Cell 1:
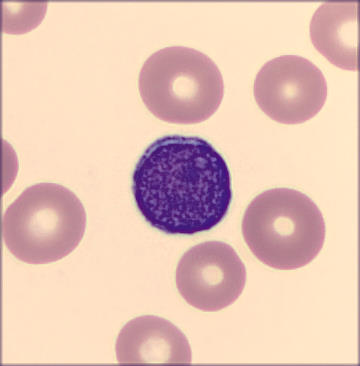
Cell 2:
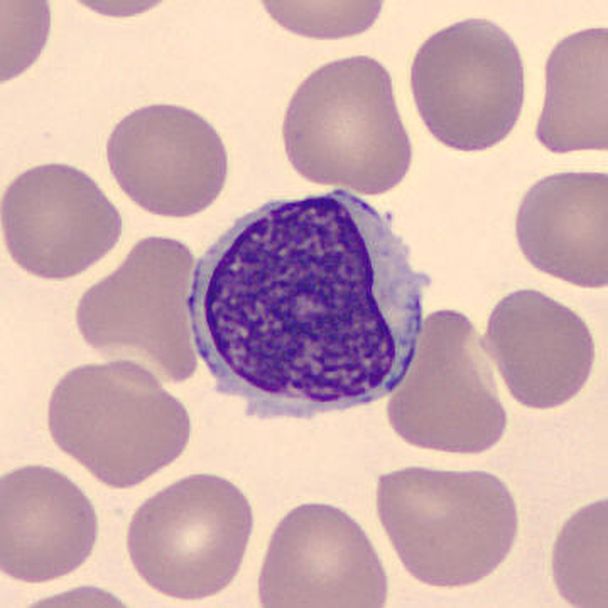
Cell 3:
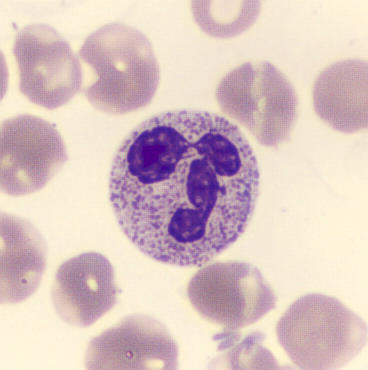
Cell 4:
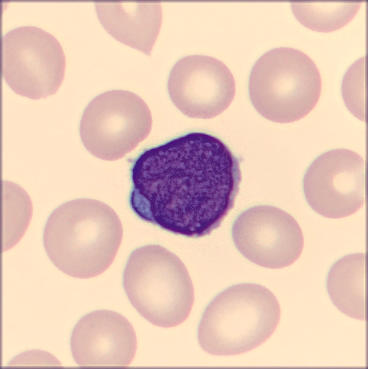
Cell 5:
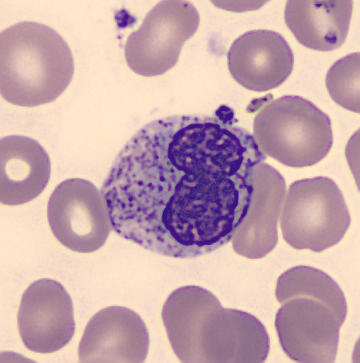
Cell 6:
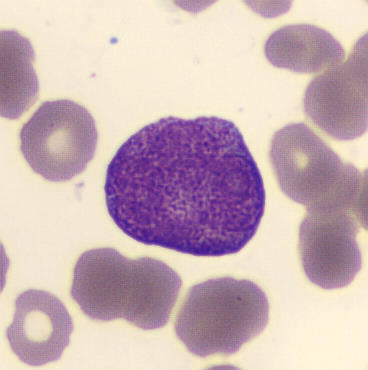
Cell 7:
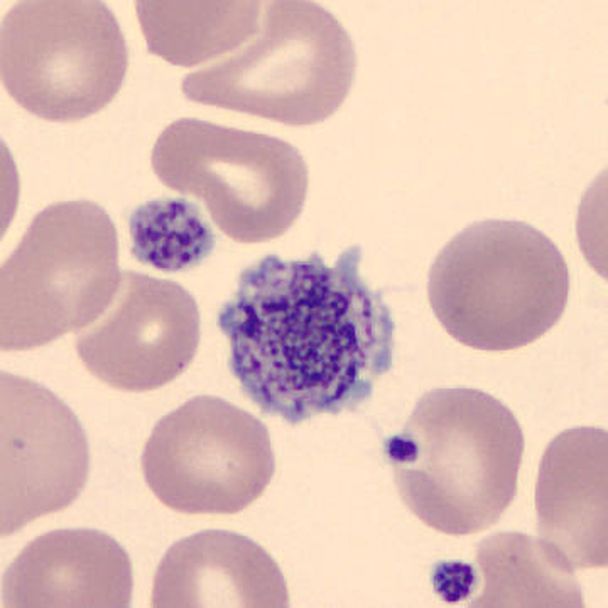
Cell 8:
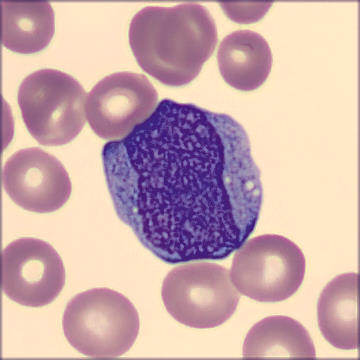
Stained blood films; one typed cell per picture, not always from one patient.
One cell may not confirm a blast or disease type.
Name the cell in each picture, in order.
Cell 1: lymphoblast
Cell 2: marginal zone lymphoma cell
Cell 3: neutrophil
Cell 4: Sézary cell
Cell 5: metamyelocyte
Cell 6: acute promyelocytic leukemia (AML-M3) cell
Cell 7: giant platelet
Cell 8: acute promyelocytic leukemia (AML-M3) cell